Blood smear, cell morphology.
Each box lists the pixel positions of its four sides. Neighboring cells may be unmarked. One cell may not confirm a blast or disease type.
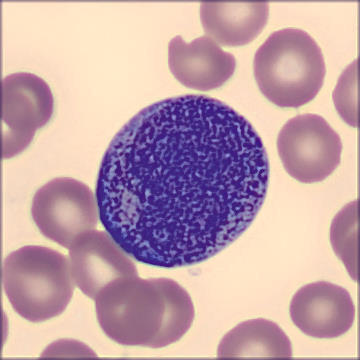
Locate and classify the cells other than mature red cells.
Acute promyelocytic leukemia (AML-M3) cell: left=95, top=94, right=268, bottom=270